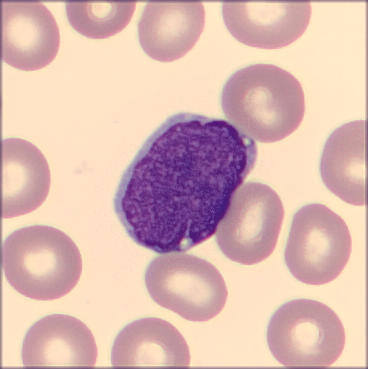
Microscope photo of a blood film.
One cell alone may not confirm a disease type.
Lymphoblast.